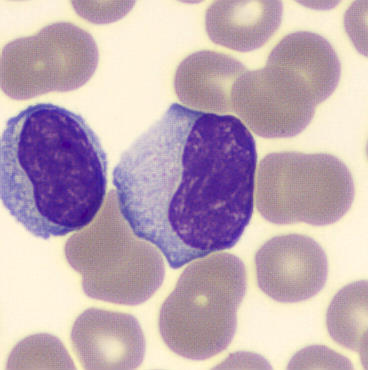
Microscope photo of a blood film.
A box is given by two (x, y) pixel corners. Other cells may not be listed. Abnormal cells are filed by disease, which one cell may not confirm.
Hyperbasophilic/activated lymphocyte: (0, 101)-(110, 240)
Hyperbasophilic/activated lymphocyte: (113, 103)-(259, 269)